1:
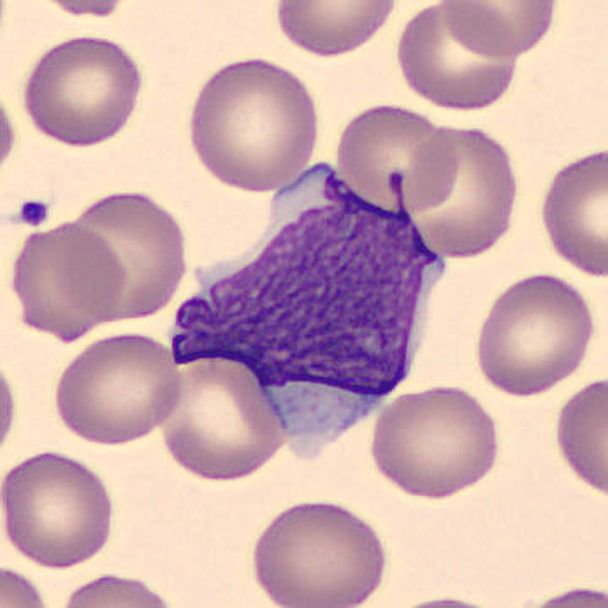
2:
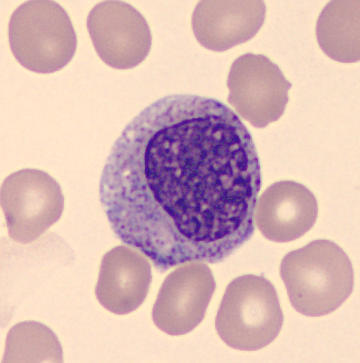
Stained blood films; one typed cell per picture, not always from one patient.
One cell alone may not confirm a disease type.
1: myeloblast
2: myelocyte